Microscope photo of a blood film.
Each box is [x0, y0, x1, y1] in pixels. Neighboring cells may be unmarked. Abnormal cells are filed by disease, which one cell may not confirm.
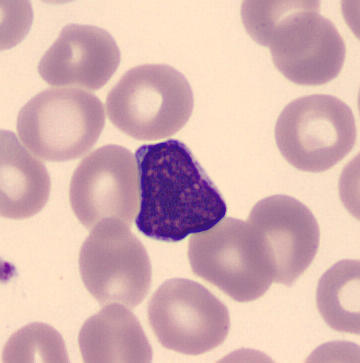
Chronic lymphocytic leukemia cell: [131, 137, 225, 242]